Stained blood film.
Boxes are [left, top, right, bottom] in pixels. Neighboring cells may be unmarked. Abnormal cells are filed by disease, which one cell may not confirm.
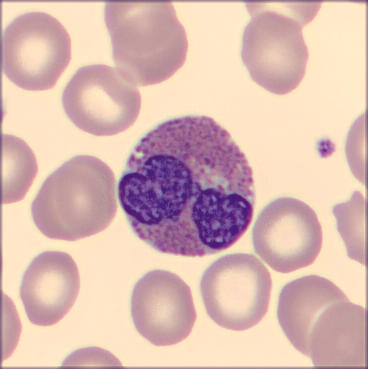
Eosinophil: [115, 113, 258, 260]